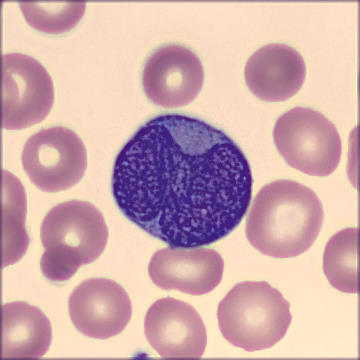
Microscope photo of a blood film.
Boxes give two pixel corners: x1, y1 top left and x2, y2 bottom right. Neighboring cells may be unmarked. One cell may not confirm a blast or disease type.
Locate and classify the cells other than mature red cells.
Acute promyelocytic leukemia (AML-M3) cell: x1=109 y1=111 x2=255 y2=250